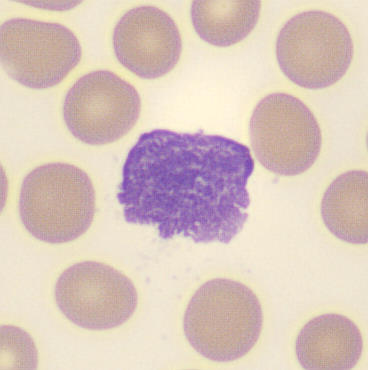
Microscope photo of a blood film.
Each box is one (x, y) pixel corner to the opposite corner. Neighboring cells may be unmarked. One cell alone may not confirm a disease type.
Lysed cell: (115, 122) to (257, 246)